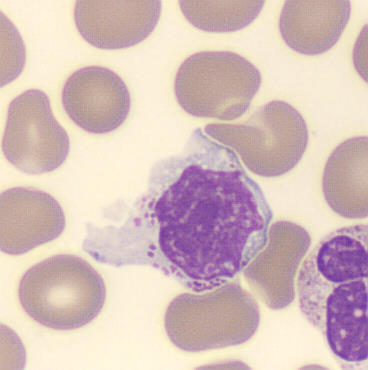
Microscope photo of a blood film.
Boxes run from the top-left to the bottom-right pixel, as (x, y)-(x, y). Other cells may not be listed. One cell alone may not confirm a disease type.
Large granular lymphocyte: (136, 131)-(273, 294)